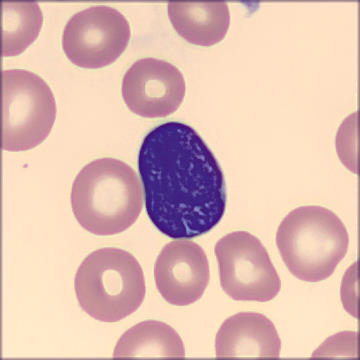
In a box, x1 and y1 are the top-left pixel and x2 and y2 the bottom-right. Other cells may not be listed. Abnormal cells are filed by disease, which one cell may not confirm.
Peripheral blood smear.
x1=137 y1=119 x2=228 y2=239: undifferentiated blast